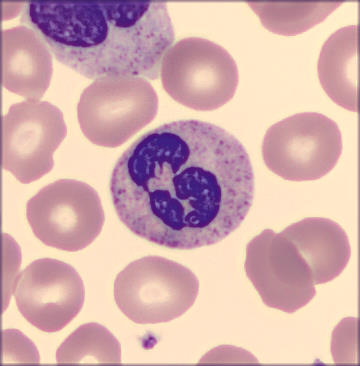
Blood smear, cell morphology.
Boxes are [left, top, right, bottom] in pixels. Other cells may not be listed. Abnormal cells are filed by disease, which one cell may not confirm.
Neutrophil: [26, 0, 176, 79]
Neutrophil: [109, 117, 255, 253]